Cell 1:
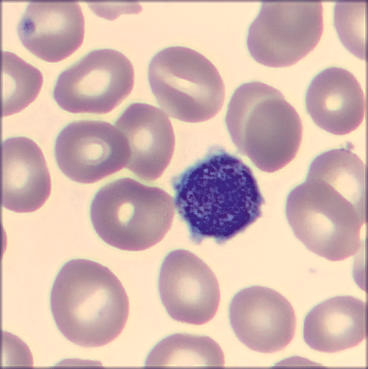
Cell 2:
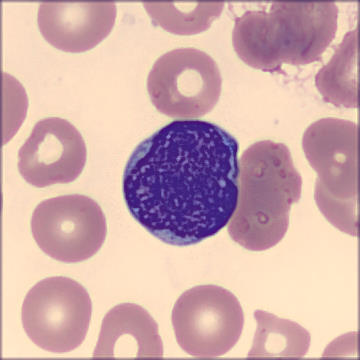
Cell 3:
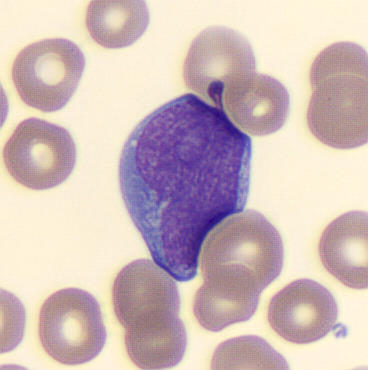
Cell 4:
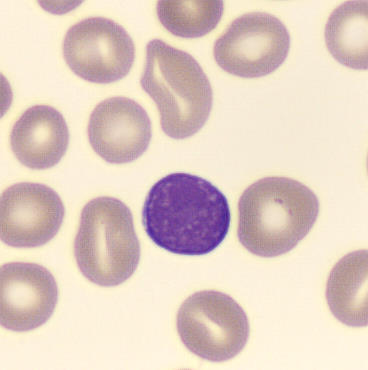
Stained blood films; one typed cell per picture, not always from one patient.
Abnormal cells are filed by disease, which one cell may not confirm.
Cell 1: giant platelet
Cell 2: undifferentiated blast
Cell 3: undifferentiated blast
Cell 4: follicular lymphoma cell